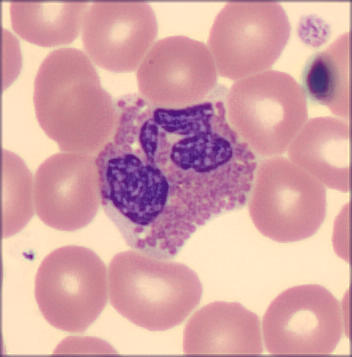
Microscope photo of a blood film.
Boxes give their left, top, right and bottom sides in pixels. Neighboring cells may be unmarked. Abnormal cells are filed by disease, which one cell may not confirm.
Eosinophil: left=94, top=90, right=255, bottom=260